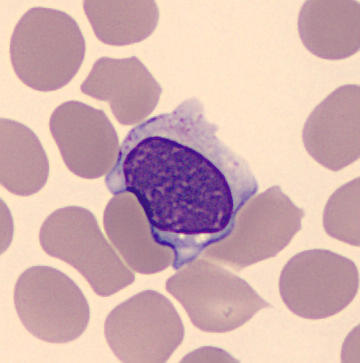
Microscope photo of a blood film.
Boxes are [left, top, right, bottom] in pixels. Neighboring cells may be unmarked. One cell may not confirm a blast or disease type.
Large granular lymphocyte: [110, 102, 254, 263]